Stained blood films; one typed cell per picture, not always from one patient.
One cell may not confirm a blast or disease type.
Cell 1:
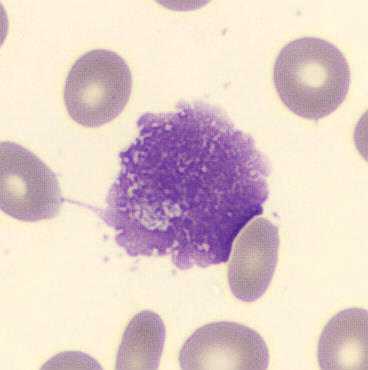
Lysed cell.
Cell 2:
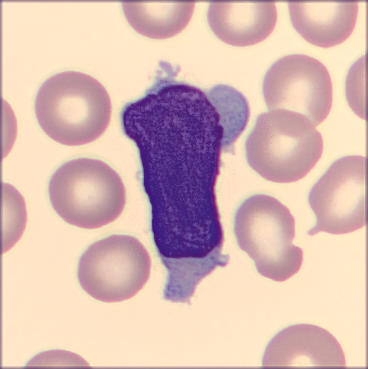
Sézary cell.
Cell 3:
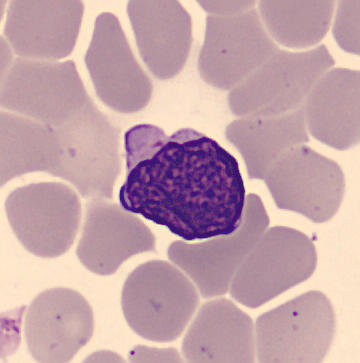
Sézary cell.